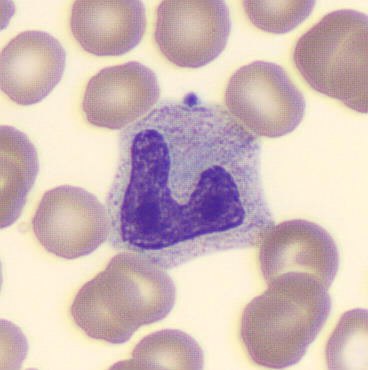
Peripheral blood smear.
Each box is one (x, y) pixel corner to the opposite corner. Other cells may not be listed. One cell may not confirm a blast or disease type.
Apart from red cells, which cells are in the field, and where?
Metamyelocyte: (101, 90) to (276, 269)